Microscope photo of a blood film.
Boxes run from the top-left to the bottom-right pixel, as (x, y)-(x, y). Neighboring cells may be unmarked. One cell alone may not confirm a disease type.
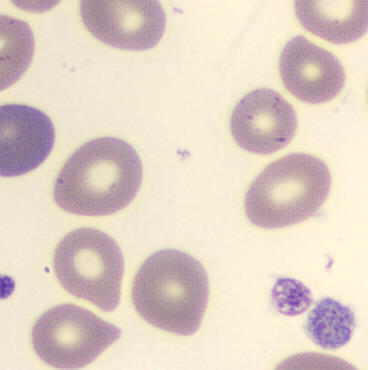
Giant platelet: (301, 287)-(362, 345)